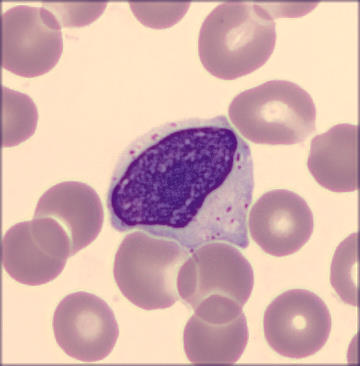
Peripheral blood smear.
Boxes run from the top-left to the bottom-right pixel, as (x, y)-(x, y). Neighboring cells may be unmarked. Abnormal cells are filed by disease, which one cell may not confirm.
(105, 115)-(255, 260): large granular lymphocyte